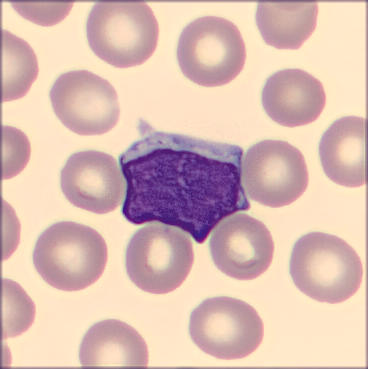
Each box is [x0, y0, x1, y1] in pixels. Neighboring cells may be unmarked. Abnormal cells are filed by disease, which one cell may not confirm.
Microscope photo of a blood film.
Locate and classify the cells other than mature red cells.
Chronic lymphocytic leukemia cell: [117, 123, 248, 243]